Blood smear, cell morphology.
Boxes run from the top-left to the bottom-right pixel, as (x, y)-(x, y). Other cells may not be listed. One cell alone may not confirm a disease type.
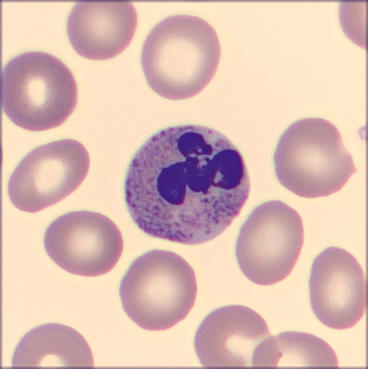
Neutrophil: (122, 121)-(251, 247)